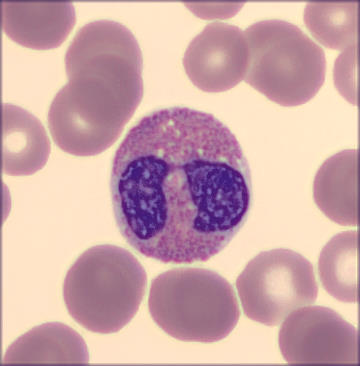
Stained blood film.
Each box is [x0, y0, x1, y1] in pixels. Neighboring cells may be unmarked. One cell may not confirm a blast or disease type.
[109, 105, 253, 265]: eosinophil